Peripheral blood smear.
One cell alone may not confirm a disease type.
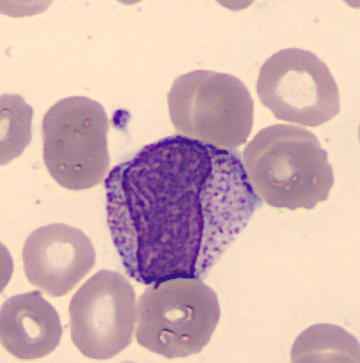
This is a myelocyte.